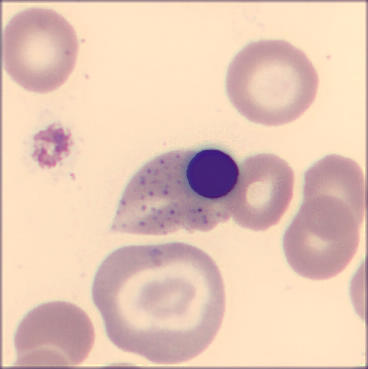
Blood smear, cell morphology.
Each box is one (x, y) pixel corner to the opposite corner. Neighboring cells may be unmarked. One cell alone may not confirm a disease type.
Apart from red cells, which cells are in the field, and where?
Erythroblast: (111, 143) to (239, 239)